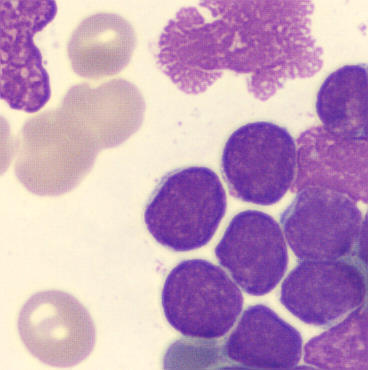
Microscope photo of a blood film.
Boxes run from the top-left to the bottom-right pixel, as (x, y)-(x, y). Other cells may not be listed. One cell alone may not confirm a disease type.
8 cells are marked: follicular lymphoma cell (7) and lysed cell (1).
(0, 0)-(101, 106): follicular lymphoma cell
(142, 162)-(226, 251): follicular lymphoma cell
(154, 253)-(241, 325): follicular lymphoma cell
(156, 0)-(313, 101): lysed cell
(216, 212)-(286, 304): follicular lymphoma cell
(220, 117)-(295, 204): follicular lymphoma cell
(224, 304)-(301, 368): follicular lymphoma cell
(279, 252)-(368, 341): follicular lymphoma cell